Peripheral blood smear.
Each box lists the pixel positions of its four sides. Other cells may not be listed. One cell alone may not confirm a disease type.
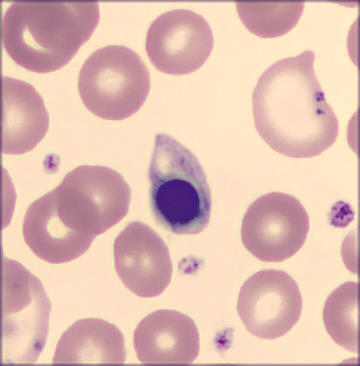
left=146, top=133, right=212, bottom=235: erythroblast